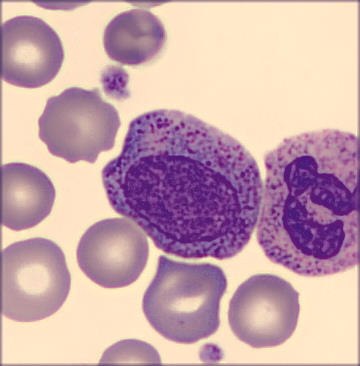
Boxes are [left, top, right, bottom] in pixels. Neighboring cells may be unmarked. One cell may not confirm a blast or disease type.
Peripheral blood smear.
Myelocyte: [101, 109, 262, 261]
Neutrophil: [261, 116, 358, 274]